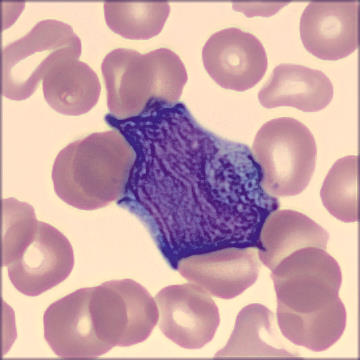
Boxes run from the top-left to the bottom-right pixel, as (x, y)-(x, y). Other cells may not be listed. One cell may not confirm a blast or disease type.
Blood smear, cell morphology.
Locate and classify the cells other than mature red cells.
Lymphoblast: (108, 95)-(276, 283)